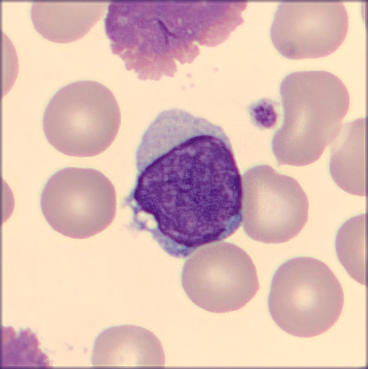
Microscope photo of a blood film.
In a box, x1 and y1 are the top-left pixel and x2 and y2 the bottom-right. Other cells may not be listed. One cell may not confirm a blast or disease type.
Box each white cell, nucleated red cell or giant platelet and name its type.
Lysed cell: x1=76 y1=0 x2=229 y2=77
Chronic lymphocytic leukemia cell: x1=127 y1=107 x2=243 y2=257